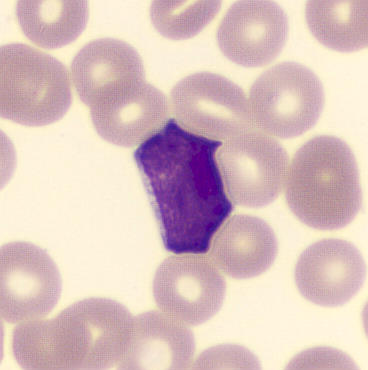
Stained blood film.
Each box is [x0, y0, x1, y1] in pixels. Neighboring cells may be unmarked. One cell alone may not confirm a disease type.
Follicular lymphoma cell: [131, 118, 234, 255]